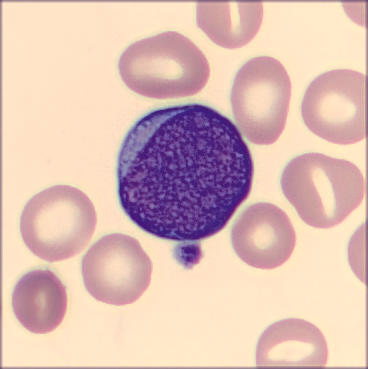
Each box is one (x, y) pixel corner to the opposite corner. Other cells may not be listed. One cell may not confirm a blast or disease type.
Peripheral blood smear.
Undifferentiated blast: (114, 101) to (254, 242)